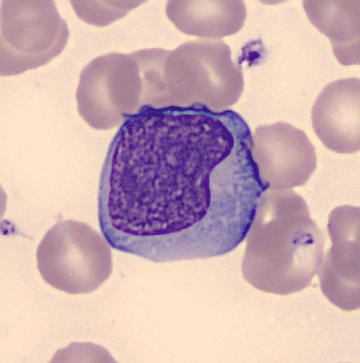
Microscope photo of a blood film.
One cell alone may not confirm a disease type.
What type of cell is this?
The cell is a hyperbasophilic/activated lymphocyte.